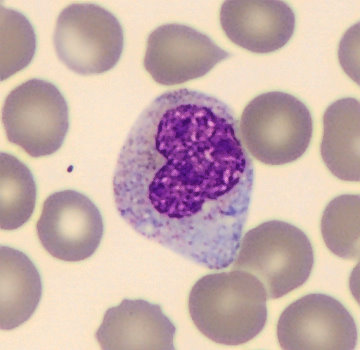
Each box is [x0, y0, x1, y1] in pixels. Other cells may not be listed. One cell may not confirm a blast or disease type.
Microscope photo of a blood film.
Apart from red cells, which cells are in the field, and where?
Metamyelocyte: [110, 87, 257, 268]